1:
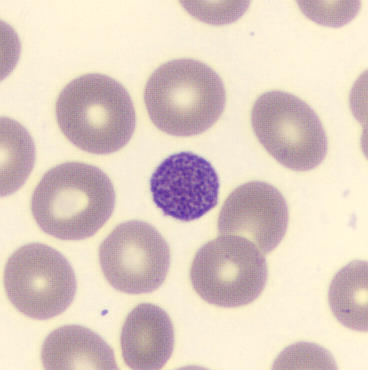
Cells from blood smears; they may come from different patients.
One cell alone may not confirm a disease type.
Giant platelet.
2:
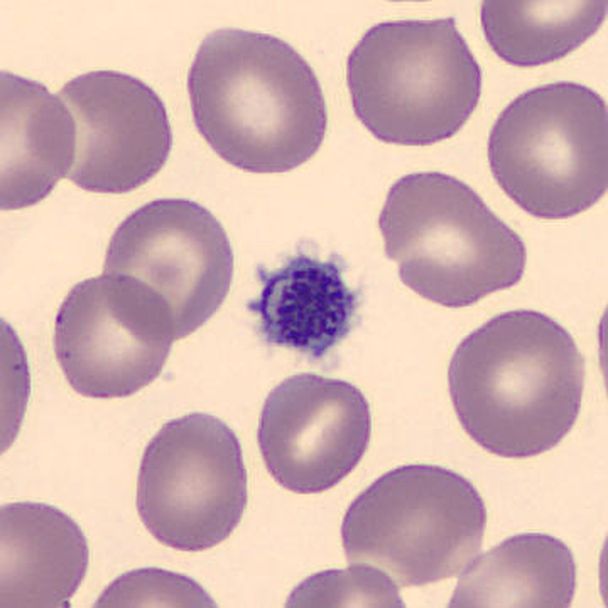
Giant platelet.
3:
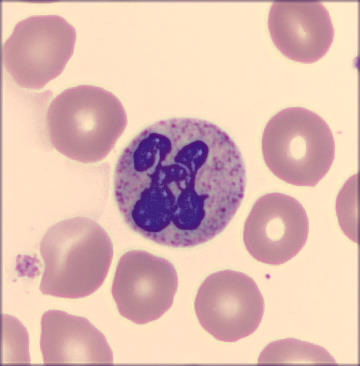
Neutrophil.
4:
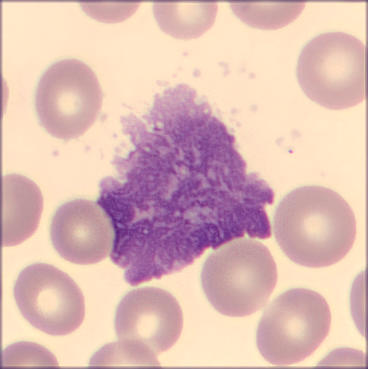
Lysed cell.